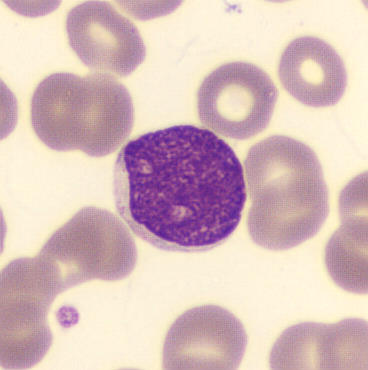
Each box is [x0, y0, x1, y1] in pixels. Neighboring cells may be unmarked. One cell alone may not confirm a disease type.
Microscope photo of a blood film.
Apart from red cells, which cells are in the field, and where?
Myeloblast: [111, 122, 247, 255]